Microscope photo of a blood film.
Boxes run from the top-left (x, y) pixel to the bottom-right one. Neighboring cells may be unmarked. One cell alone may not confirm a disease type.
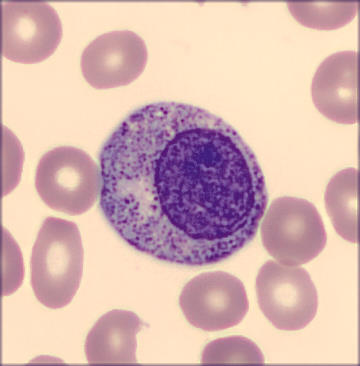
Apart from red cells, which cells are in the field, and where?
Myelocyte: (92, 98) to (270, 269)